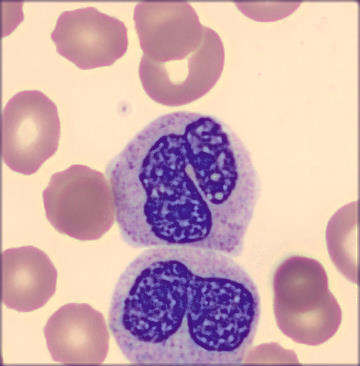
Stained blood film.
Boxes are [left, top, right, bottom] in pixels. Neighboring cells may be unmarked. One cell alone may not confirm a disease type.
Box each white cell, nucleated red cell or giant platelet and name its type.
Metamyelocyte: [106, 243, 262, 366]
Neutrophil: [107, 108, 258, 261]